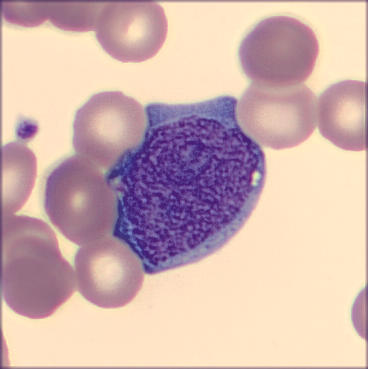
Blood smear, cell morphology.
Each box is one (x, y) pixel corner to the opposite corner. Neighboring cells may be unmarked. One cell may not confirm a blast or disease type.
Lymphoblast: (104, 97) to (267, 275)